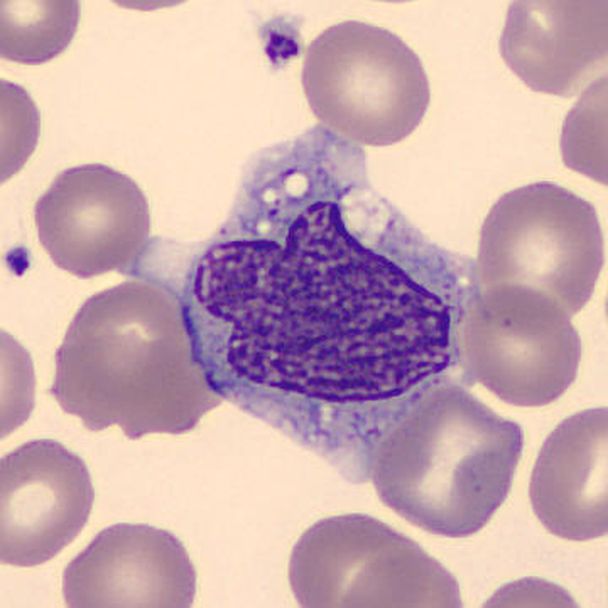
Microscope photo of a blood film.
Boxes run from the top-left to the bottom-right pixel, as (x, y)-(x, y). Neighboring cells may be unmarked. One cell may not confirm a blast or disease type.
Monocyte: (181, 124)-(468, 481)